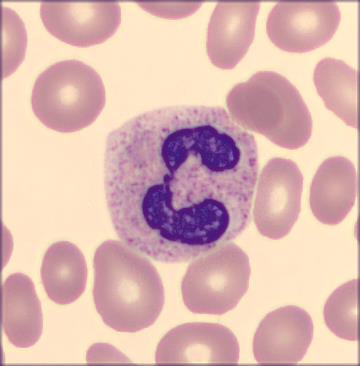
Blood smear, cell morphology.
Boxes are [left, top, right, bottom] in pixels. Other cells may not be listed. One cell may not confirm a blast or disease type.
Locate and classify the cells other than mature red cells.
Neutrophil: [100, 103, 257, 265]